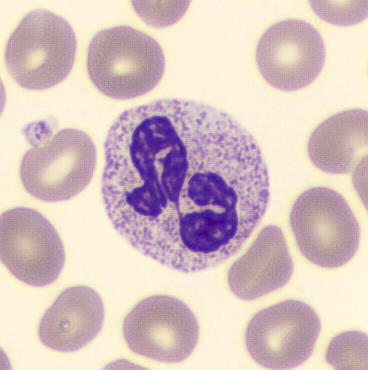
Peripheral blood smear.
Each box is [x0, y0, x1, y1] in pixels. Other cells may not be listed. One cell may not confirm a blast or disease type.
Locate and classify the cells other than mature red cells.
Neutrophil: [95, 93, 273, 277]